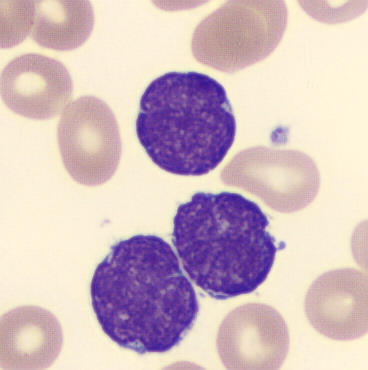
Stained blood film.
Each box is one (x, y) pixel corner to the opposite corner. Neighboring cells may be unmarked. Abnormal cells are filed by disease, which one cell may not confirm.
3 cells are marked: mantle cell lymphoma cell (3).
Mantle cell lymphoma cell: (88, 232) to (200, 355)
Mantle cell lymphoma cell: (134, 68) to (238, 177)
Mantle cell lymphoma cell: (170, 189) to (277, 301)